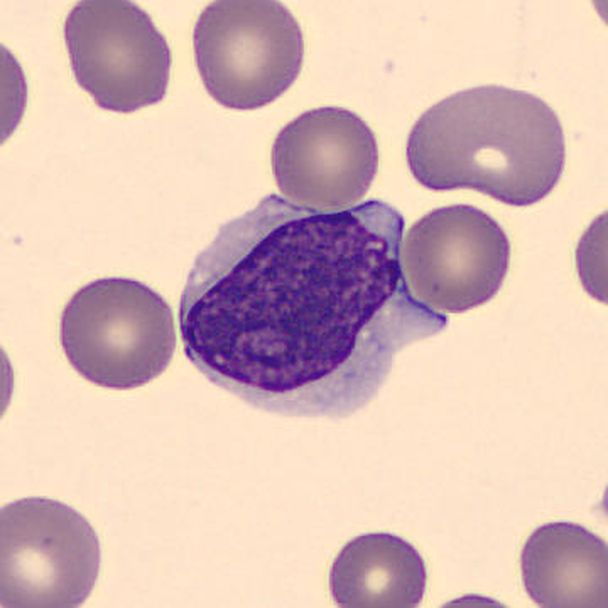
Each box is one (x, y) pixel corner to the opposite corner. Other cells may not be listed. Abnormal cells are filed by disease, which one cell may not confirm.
Stained blood film.
(174, 191) to (417, 424): marginal zone lymphoma cell